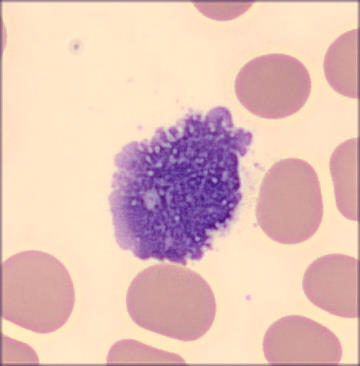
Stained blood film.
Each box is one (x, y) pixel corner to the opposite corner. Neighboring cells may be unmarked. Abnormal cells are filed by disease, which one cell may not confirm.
Lysed cell: (105, 107) to (249, 267)